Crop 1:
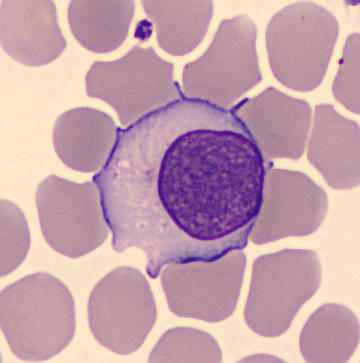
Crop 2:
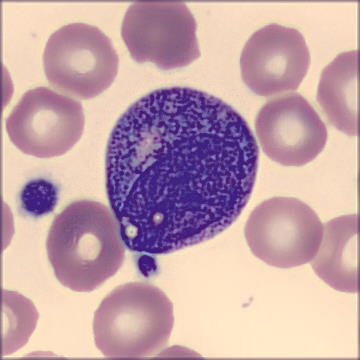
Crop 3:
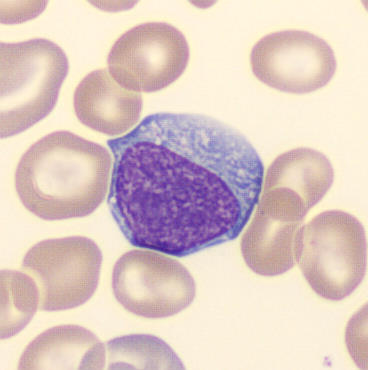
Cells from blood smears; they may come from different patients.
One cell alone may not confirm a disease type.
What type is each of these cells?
Crop 1: hyperbasophilic/activated lymphocyte
Crop 2: promyelocyte
Crop 3: hyperbasophilic/activated lymphocyte